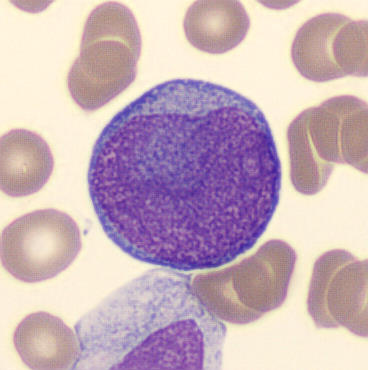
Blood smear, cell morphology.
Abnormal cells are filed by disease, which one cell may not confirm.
Classified as a monoblast.